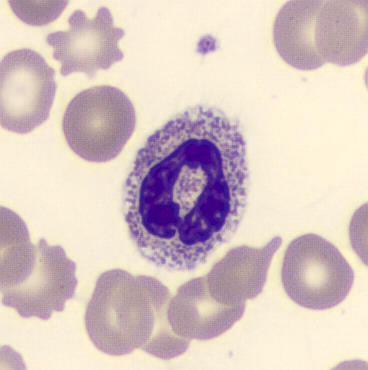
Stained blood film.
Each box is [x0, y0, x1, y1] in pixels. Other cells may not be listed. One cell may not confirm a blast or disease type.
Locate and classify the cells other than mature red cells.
Neutrophil: [121, 103, 254, 273]